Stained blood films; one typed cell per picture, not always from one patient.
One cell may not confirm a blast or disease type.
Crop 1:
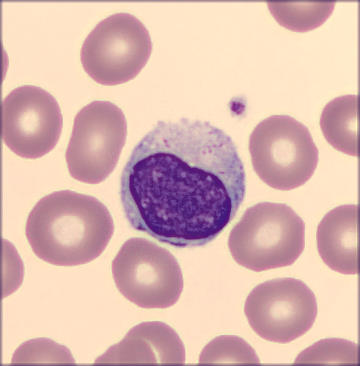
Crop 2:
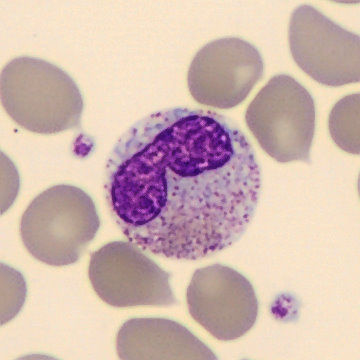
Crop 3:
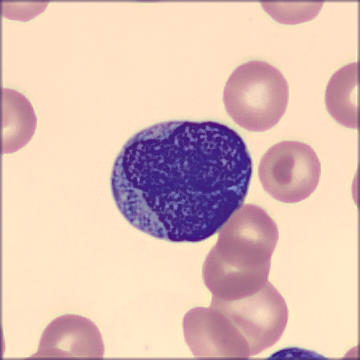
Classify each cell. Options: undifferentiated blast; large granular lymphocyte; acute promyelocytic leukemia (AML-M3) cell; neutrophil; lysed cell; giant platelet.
Crop 1: large granular lymphocyte
Crop 2: neutrophil
Crop 3: acute promyelocytic leukemia (AML-M3) cell